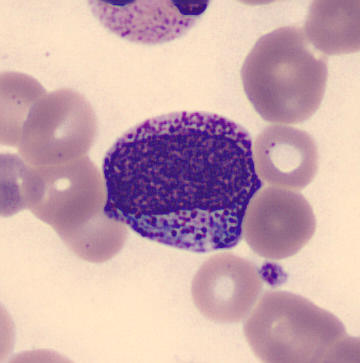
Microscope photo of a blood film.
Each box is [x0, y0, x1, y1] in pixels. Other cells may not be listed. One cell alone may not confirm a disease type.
Promyelocyte: [100, 105, 261, 253]